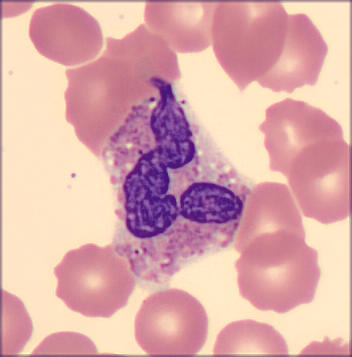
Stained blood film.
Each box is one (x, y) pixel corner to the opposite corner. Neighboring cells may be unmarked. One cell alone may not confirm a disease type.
Eosinophil: (101, 76) to (248, 289)